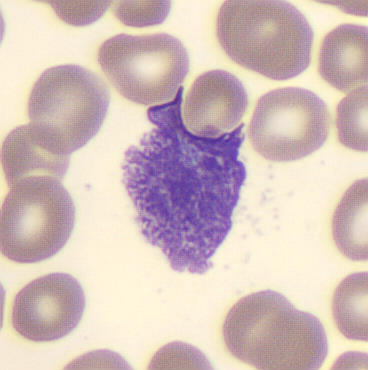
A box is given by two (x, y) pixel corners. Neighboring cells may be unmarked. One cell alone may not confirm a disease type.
Stained blood film.
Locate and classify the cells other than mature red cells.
Lysed cell: (118, 102)-(252, 275)